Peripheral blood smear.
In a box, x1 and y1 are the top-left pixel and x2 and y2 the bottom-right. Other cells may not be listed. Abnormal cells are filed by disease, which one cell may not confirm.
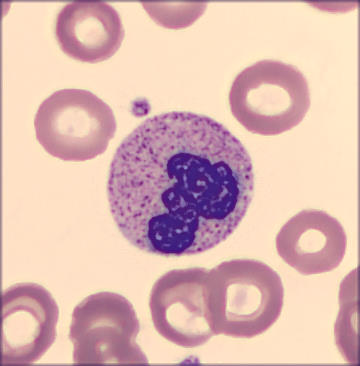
Neutrophil: x1=105 y1=107 x2=254 y2=256